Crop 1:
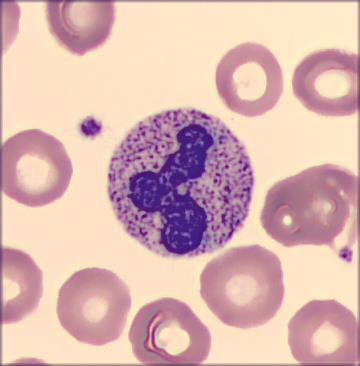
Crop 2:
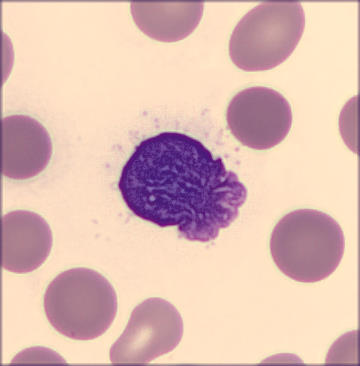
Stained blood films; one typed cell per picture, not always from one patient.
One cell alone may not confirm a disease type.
Crop 1: neutrophil
Crop 2: lysed cell